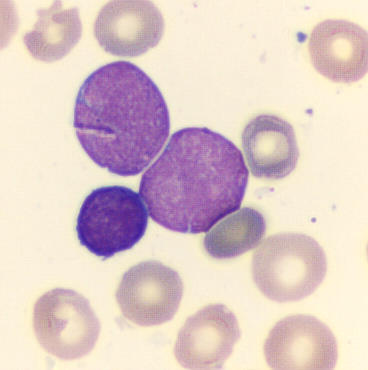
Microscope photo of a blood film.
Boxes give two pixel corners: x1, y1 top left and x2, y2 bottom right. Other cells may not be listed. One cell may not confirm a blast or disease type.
x1=71 y1=59 x2=169 y2=176: lymphoblast
x1=140 y1=125 x2=247 y2=234: lymphoblast